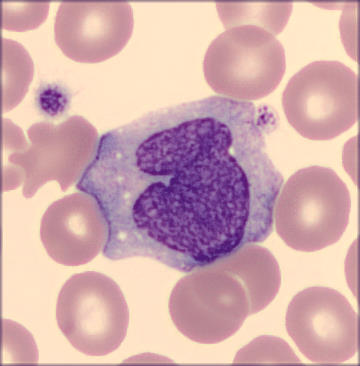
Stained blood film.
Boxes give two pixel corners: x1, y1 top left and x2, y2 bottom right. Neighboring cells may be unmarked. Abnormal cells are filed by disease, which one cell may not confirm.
Monocyte: x1=76 y1=96 x2=284 y2=275